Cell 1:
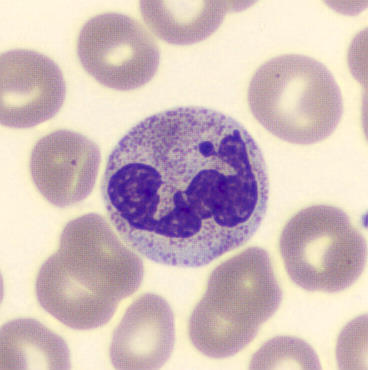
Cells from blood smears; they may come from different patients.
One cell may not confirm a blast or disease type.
Neutrophil.
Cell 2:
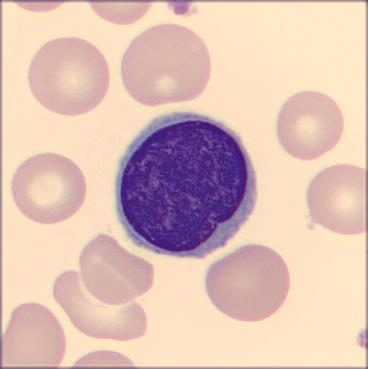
Sézary cell.